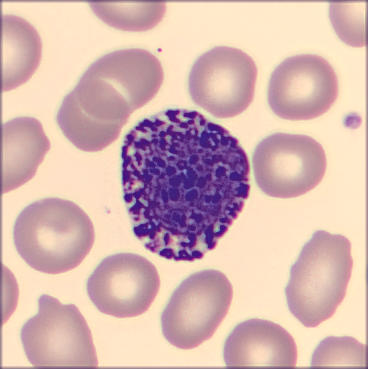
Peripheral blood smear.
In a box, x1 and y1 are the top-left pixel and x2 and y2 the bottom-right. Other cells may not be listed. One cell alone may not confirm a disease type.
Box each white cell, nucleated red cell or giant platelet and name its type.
Basophil: x1=117 y1=103 x2=251 y2=264